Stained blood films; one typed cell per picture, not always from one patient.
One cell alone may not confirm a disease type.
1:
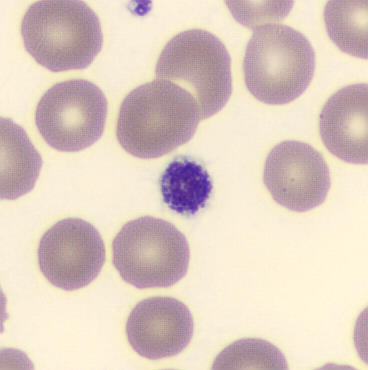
Giant platelet.
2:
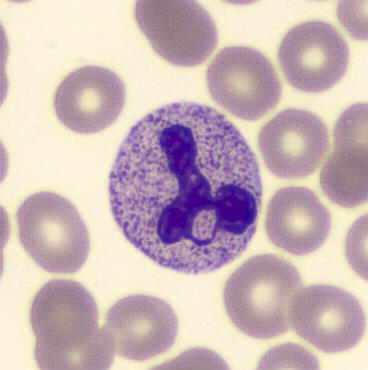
Neutrophil.
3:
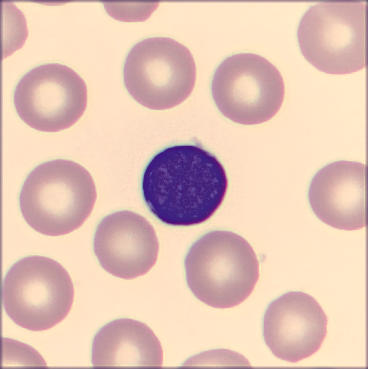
Follicular lymphoma cell.